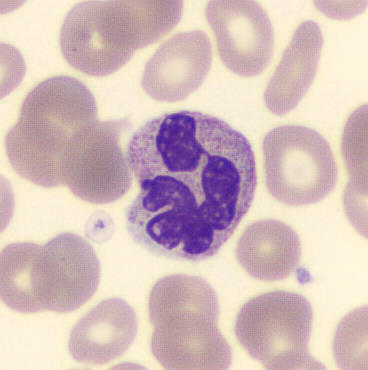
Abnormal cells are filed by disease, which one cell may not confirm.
Peripheral blood smear.
Cell type: neutrophil.